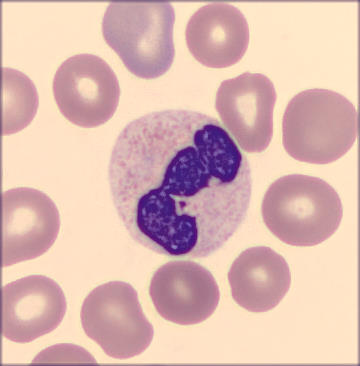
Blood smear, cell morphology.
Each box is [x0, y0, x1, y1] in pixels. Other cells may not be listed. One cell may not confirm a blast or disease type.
[107, 105, 251, 257]: neutrophil